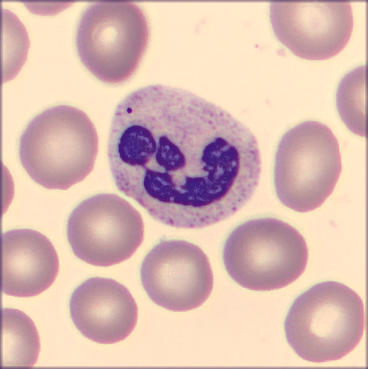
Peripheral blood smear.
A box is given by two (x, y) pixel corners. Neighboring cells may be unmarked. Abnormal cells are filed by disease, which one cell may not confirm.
(104, 82)-(259, 230): neutrophil